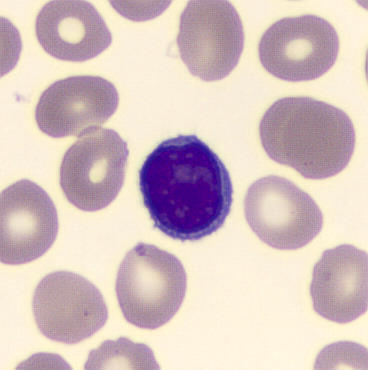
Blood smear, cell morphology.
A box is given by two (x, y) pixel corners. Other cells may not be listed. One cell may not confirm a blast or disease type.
(136, 131)-(235, 242): lymphocyte